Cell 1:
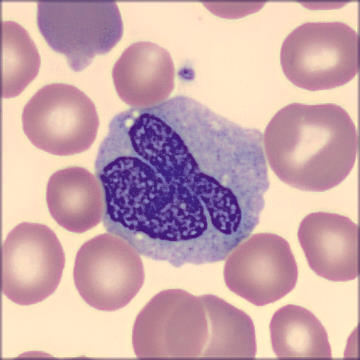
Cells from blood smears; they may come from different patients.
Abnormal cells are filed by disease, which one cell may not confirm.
Monocyte.
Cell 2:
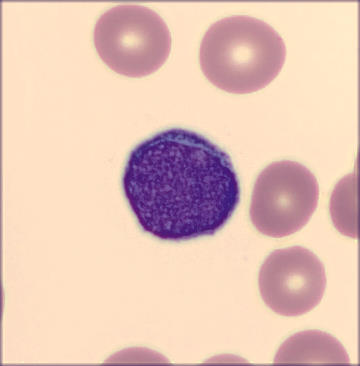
Lymphoblast.